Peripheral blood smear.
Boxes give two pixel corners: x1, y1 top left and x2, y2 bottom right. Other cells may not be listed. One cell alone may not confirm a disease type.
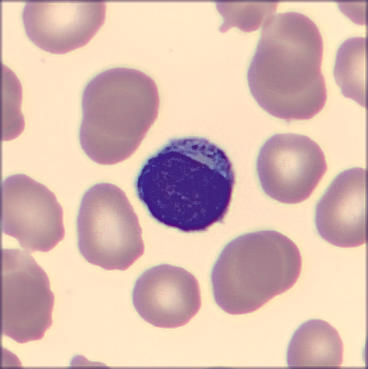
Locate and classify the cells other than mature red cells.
Lymphocyte: x1=134 y1=134 x2=236 y2=233